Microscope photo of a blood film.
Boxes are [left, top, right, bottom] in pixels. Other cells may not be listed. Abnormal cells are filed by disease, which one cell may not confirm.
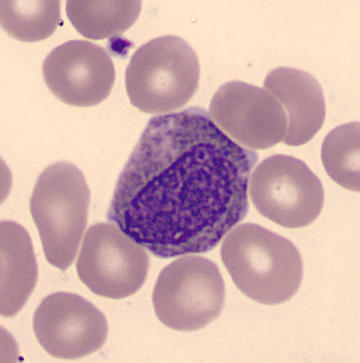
[107, 108, 253, 259]: myelocyte